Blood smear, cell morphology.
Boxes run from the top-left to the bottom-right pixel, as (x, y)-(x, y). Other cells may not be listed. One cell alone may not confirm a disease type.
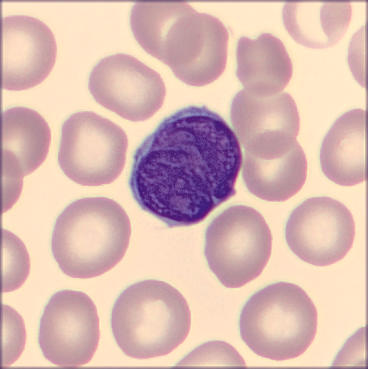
Sézary cell: (127, 104)-(243, 227)